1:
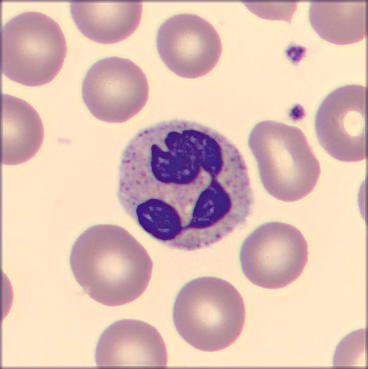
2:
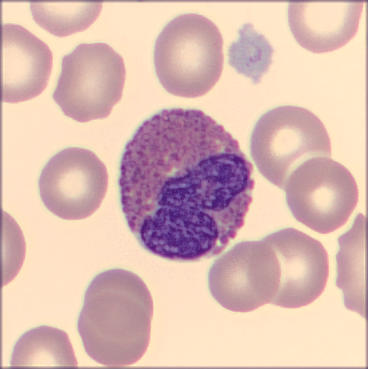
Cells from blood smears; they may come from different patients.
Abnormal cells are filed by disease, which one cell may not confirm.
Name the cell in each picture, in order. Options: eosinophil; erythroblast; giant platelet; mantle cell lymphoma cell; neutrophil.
1: neutrophil
2: eosinophil